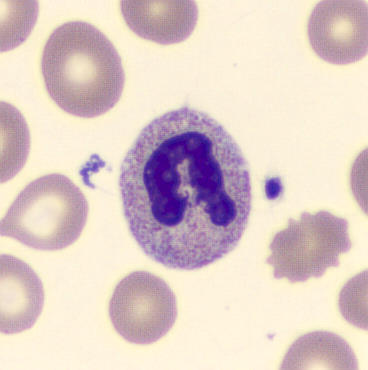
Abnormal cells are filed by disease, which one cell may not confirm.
Blood smear, cell morphology.
Classified as a neutrophil.